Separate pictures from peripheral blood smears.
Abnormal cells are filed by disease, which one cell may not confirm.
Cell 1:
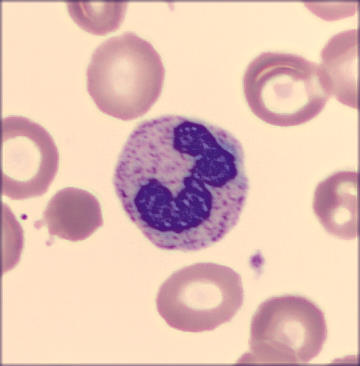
Neutrophil.
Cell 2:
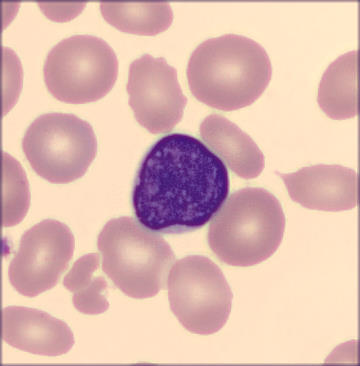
Lymphoblast.
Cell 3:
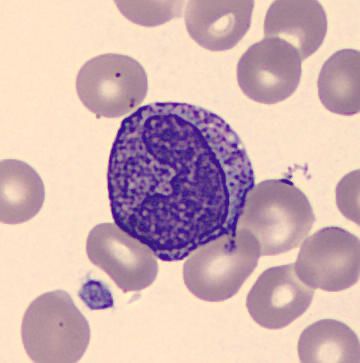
Metamyelocyte.
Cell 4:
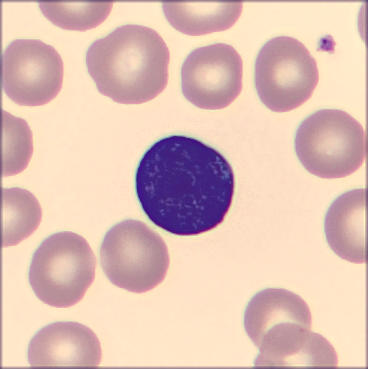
Lymphoblast.